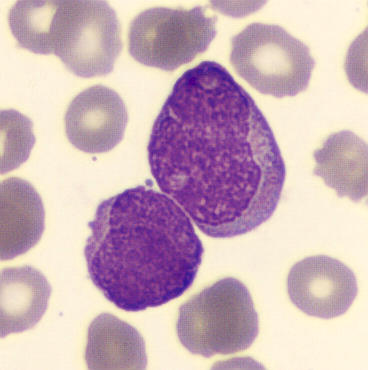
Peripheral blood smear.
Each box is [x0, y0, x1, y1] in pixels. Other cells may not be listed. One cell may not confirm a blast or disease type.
[82, 183, 204, 312]: acute promyelocytic leukemia (AML-M3) cell
[143, 61, 287, 241]: acute promyelocytic leukemia (AML-M3) cell